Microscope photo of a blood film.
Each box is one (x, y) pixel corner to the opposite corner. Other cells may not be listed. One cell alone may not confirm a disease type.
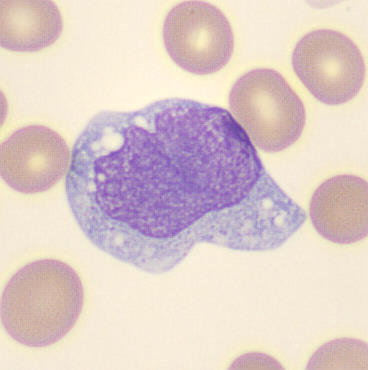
Monocyte: (62, 89) to (305, 276)